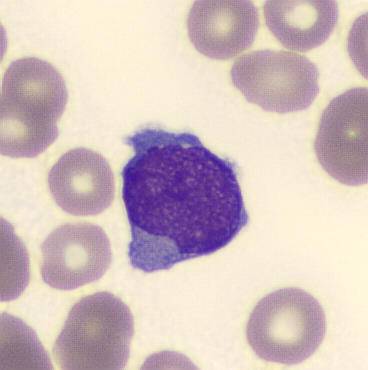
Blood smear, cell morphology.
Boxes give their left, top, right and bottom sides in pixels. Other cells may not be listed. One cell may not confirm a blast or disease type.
left=117, top=120, right=249, bottom=273: undifferentiated blast